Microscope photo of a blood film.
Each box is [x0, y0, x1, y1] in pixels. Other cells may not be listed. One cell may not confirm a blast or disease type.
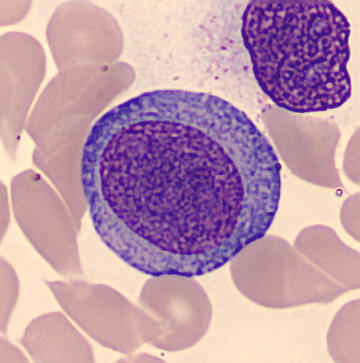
[82, 86, 279, 279]: monoblast